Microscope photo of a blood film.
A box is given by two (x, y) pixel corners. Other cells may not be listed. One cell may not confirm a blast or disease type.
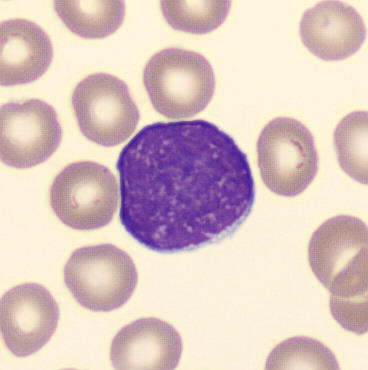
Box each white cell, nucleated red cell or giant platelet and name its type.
Mantle cell lymphoma cell: (112, 115)-(259, 257)